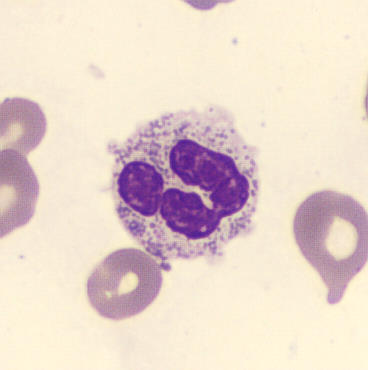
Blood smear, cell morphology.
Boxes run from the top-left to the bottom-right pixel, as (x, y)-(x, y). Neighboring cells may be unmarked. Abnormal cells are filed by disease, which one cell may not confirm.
Neutrophil: (110, 106)-(261, 266)
Neutrophil: (156, 0)-(258, 10)